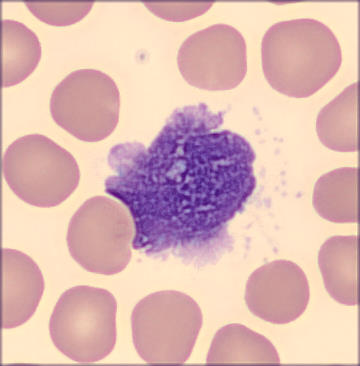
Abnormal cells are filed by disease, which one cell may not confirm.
Blood smear, cell morphology.
Lysed cell.